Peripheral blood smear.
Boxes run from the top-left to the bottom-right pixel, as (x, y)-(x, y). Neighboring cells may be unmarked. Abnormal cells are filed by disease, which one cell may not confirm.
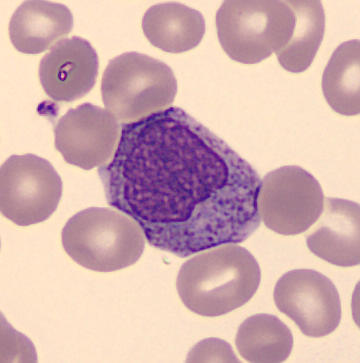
(99, 105)-(262, 258): myelocyte